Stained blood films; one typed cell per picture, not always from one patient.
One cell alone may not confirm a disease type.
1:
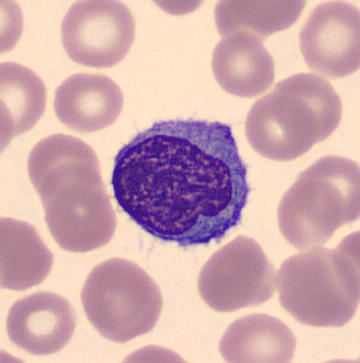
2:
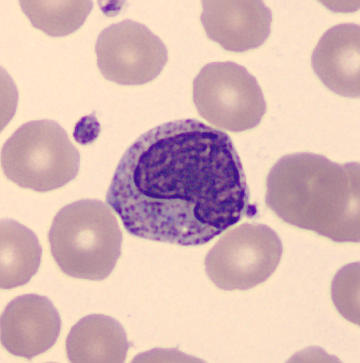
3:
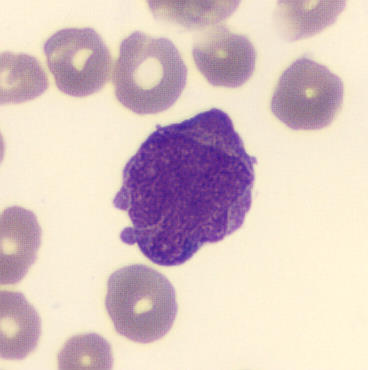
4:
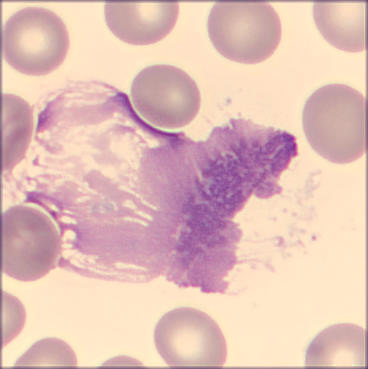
1: hyperbasophilic/activated lymphocyte
2: metamyelocyte
3: acute promyelocytic leukemia (AML-M3) cell
4: lysed cell